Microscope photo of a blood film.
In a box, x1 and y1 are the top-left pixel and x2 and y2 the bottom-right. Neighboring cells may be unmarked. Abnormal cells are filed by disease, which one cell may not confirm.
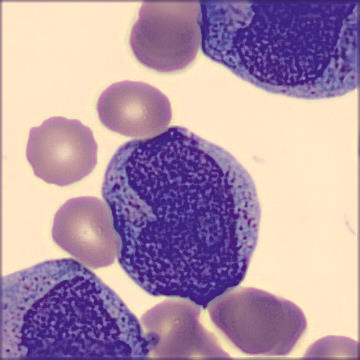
x1=100 y1=123 x2=263 y2=306: acute promyelocytic leukemia (AML-M3) cell